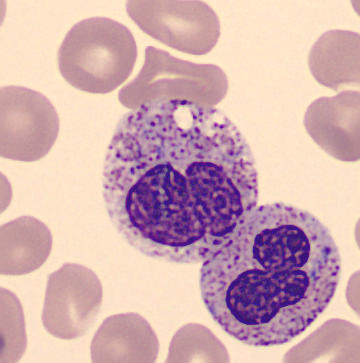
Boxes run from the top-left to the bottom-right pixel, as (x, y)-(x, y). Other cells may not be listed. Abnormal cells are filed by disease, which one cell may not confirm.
Peripheral blood smear.
Metamyelocyte: (98, 100)-(255, 266)
Metamyelocyte: (197, 201)-(341, 348)